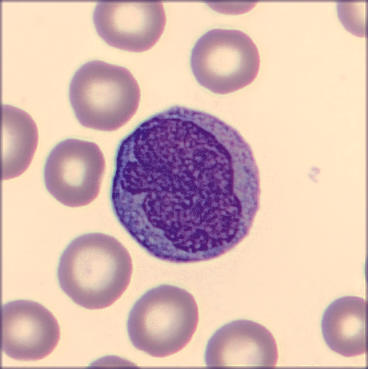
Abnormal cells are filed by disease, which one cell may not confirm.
Stained blood film.
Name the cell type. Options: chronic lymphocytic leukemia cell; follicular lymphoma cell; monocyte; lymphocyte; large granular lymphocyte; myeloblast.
The cell is a monocyte.